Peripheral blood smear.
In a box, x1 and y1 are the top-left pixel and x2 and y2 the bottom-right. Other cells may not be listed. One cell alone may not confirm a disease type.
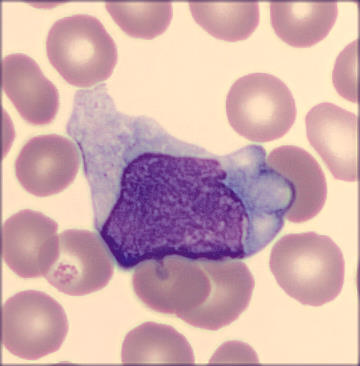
x1=33 y1=76 x2=235 y2=233: hyperbasophilic/activated lymphocyte